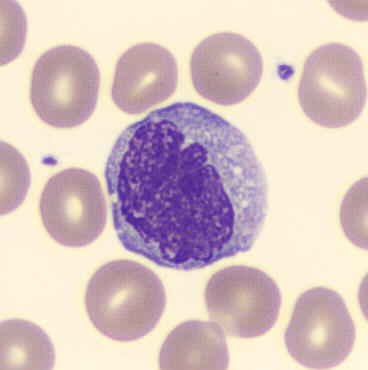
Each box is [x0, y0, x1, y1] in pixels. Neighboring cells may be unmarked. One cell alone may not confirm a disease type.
Stained blood film.
[102, 100, 270, 273]: monocyte